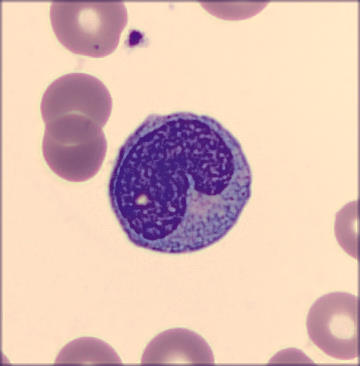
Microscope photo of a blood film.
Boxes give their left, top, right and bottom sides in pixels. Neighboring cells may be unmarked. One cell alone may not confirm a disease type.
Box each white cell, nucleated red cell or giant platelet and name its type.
Monocyte: left=106, top=107, right=253, bottom=255